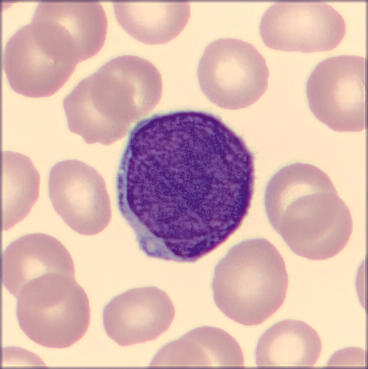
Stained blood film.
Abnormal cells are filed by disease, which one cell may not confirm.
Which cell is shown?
Sézary cell.